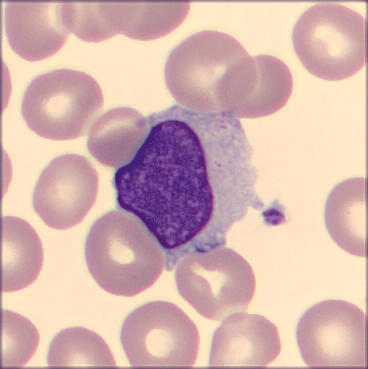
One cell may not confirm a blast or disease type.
Stained blood film.
Hyperbasophilic/activated lymphocyte.